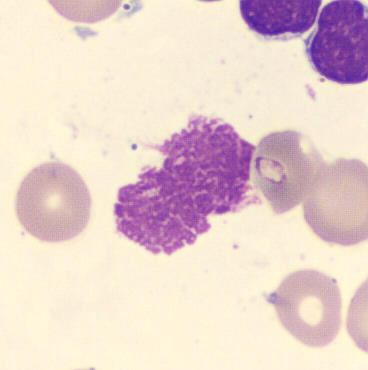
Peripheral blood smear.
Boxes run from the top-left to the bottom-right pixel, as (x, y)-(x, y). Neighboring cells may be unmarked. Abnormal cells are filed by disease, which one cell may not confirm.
(112, 112)-(261, 258): lysed cell